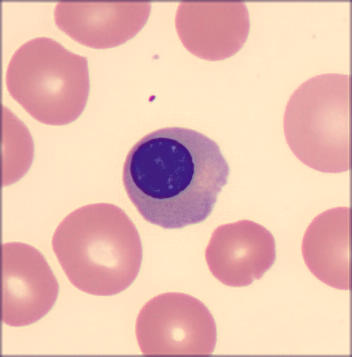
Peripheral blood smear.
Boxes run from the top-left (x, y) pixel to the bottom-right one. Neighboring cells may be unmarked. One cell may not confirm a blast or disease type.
(123, 124) to (229, 229): erythroblast